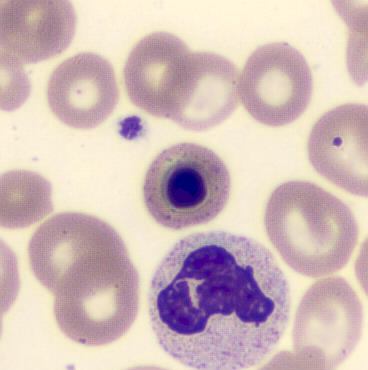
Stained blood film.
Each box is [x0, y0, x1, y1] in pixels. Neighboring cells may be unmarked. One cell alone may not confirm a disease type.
Erythroblast: [141, 141, 233, 229]